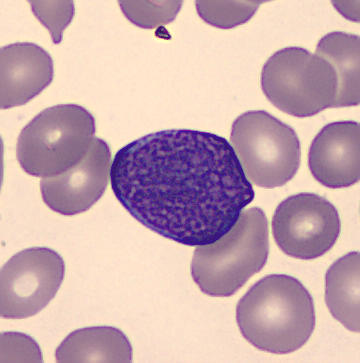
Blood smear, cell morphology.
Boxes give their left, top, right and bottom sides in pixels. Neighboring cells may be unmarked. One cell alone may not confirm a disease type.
Undifferentiated blast: left=109, top=125, right=253, bottom=247